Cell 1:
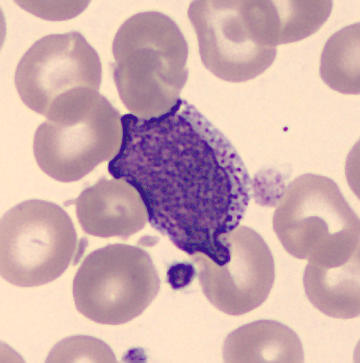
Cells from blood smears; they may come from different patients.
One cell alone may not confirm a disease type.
Myelocyte.
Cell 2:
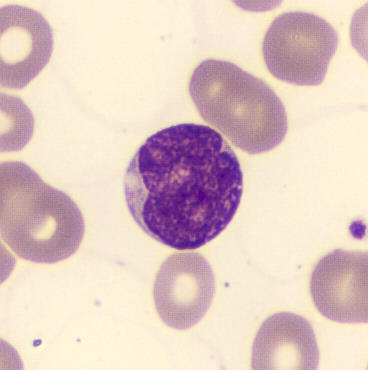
Myeloblast.